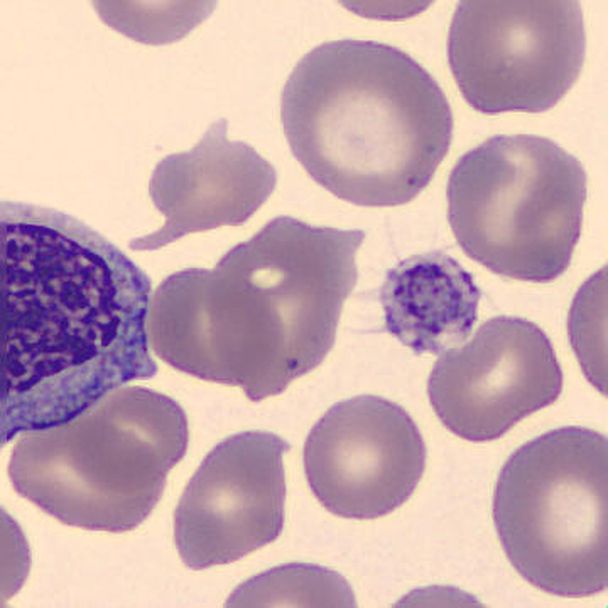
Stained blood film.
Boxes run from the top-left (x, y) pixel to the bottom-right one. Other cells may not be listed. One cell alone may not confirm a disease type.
Giant platelet: (368, 212) to (521, 463)